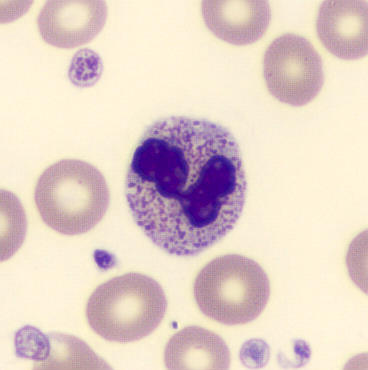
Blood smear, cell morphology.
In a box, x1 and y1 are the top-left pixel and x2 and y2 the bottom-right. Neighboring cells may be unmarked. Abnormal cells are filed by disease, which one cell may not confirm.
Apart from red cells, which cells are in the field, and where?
Neutrophil: x1=123 y1=113 x2=251 y2=260